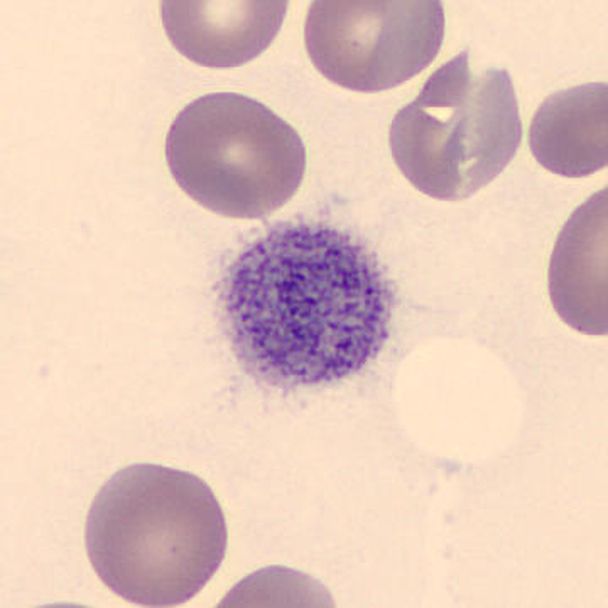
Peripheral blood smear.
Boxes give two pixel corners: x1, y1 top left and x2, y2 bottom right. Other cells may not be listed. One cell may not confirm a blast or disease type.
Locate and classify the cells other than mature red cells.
Giant platelet: x1=213 y1=213 x2=399 y2=394